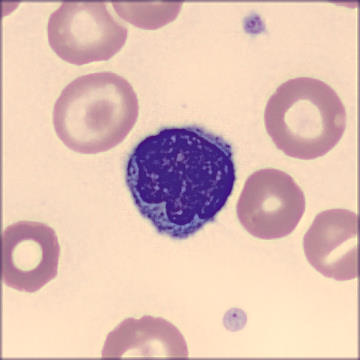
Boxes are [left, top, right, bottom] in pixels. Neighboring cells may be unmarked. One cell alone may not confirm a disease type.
Peripheral blood smear.
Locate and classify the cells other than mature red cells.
Large granular lymphocyte: [124, 122, 237, 240]